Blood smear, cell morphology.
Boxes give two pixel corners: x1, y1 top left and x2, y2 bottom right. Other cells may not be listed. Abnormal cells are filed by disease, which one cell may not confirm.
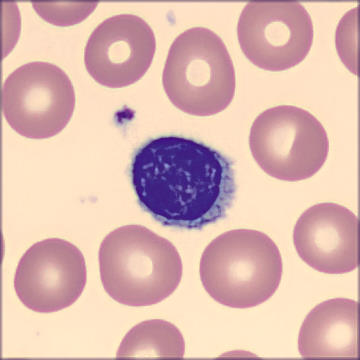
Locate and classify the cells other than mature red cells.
Chronic lymphocytic leukemia cell: x1=128 y1=132 x2=238 y2=232